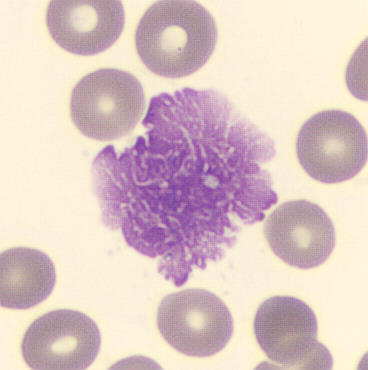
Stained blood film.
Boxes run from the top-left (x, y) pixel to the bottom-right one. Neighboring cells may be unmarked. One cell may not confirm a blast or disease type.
(91, 85) to (275, 290): lysed cell